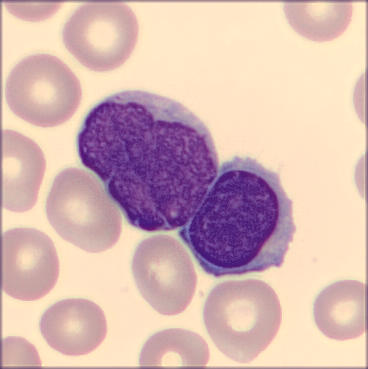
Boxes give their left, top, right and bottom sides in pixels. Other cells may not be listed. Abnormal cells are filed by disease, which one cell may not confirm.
Peripheral blood smear.
Lymphoblast: left=74, top=87, right=216, bottom=232
Lymphoblast: left=180, top=155, right=295, bottom=277